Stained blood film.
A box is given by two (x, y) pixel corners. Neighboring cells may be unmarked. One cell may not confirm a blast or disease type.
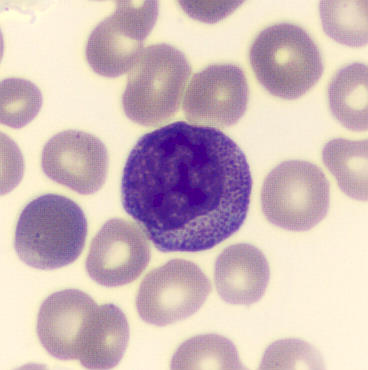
Myelocyte: (117, 119)-(257, 256)